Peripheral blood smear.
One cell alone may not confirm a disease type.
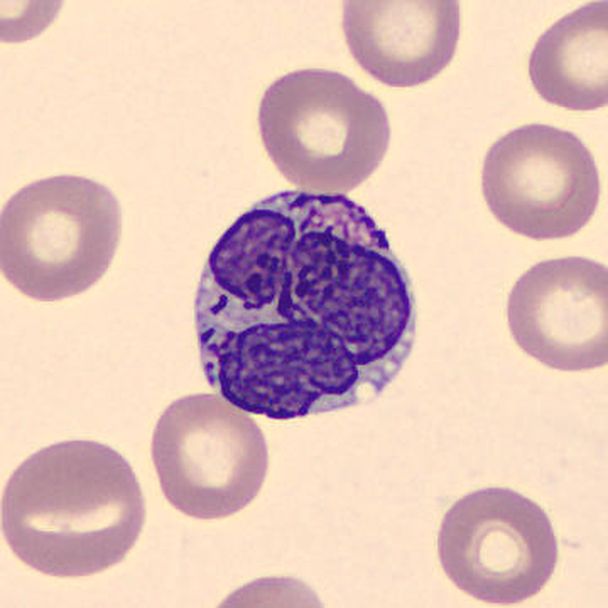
This is a basophil.